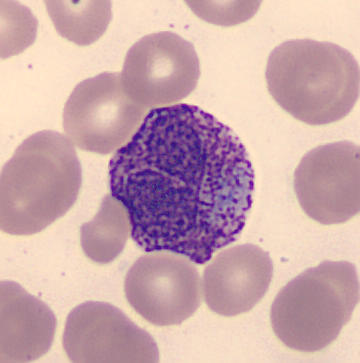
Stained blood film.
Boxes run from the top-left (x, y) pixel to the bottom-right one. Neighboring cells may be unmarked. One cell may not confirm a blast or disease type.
(107, 103) to (256, 264): promyelocyte